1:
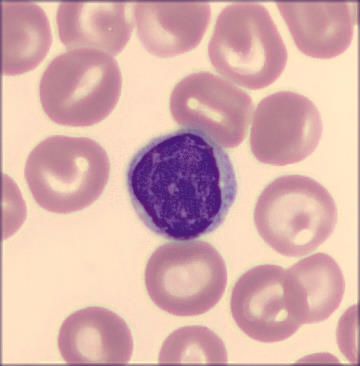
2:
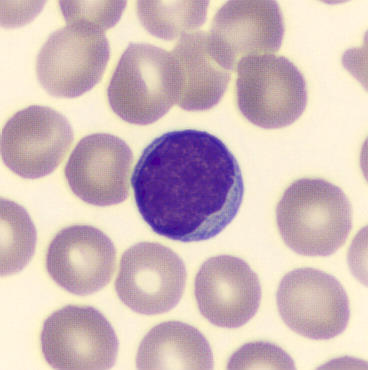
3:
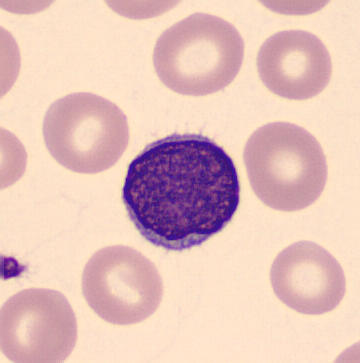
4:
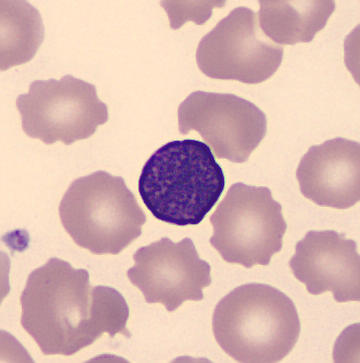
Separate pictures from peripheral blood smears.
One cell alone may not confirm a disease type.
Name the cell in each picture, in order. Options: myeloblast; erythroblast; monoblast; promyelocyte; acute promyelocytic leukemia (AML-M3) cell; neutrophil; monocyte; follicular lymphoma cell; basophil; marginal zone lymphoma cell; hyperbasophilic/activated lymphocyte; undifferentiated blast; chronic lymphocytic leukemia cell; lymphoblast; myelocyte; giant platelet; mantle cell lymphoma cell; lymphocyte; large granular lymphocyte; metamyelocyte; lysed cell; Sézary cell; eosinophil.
1: lymphocyte
2: marginal zone lymphoma cell
3: marginal zone lymphoma cell
4: follicular lymphoma cell